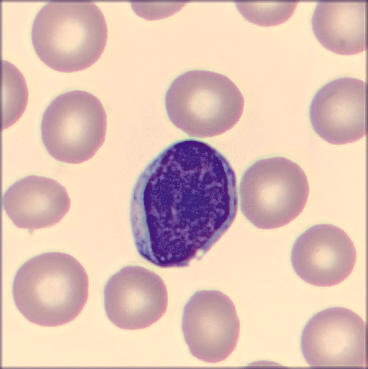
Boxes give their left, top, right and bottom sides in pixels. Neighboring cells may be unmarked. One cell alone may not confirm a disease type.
Microscope photo of a blood film.
Chronic lymphocytic leukemia cell: left=128, top=136, right=238, bottom=268